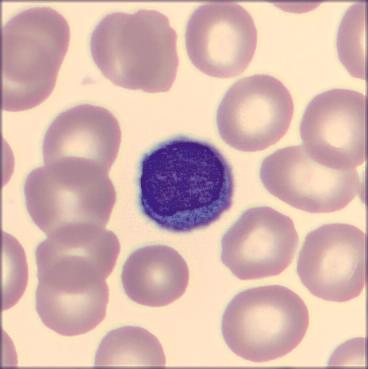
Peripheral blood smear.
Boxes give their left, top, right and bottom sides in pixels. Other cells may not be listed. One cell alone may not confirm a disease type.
Lymphocyte: left=135, top=133, right=233, bottom=233